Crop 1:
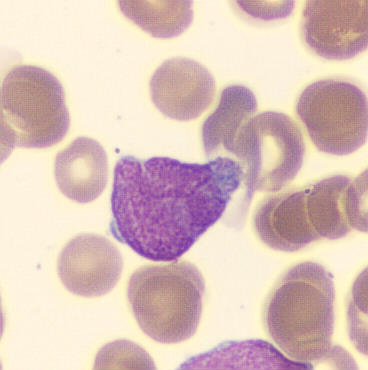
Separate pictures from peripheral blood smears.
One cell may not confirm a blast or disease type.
Acute promyelocytic leukemia (AML-M3) cell.
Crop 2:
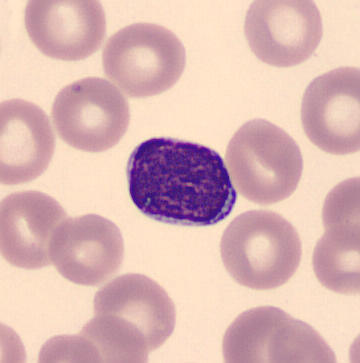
Chronic lymphocytic leukemia cell.
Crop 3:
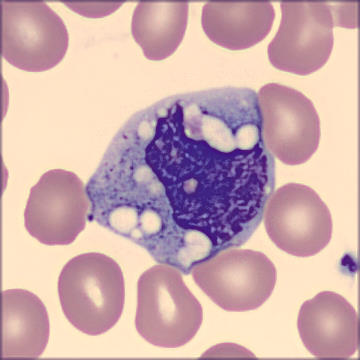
Monocyte.
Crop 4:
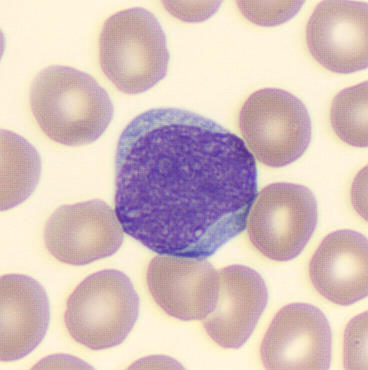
Mantle cell lymphoma cell.
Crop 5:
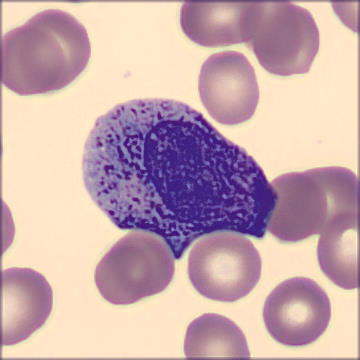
Acute promyelocytic leukemia (AML-M3) cell.
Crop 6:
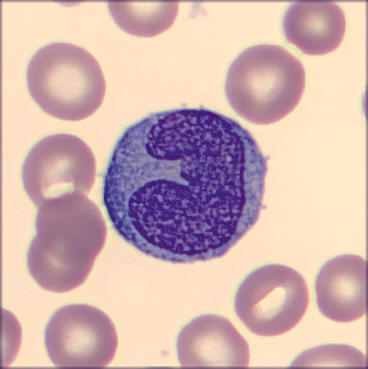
Monocyte.